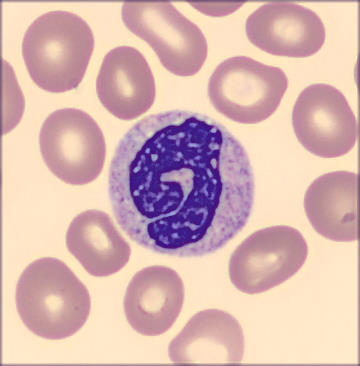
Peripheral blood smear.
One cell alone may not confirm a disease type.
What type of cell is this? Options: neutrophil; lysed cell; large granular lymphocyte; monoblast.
Neutrophil.